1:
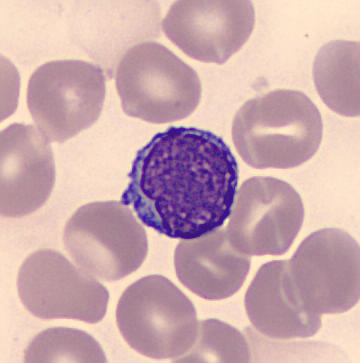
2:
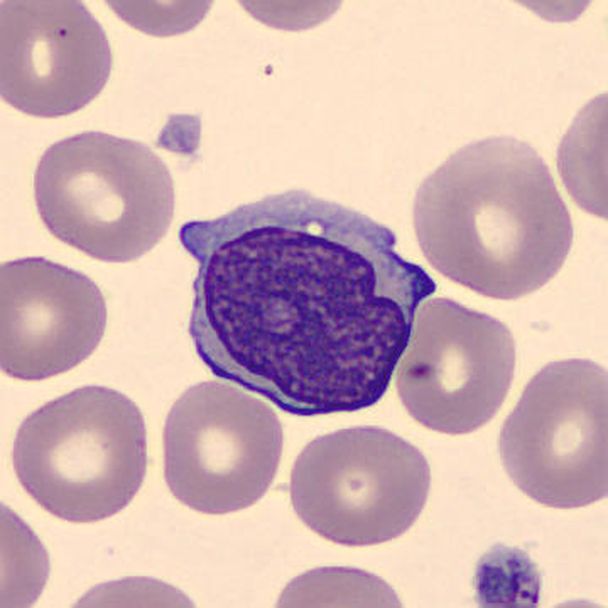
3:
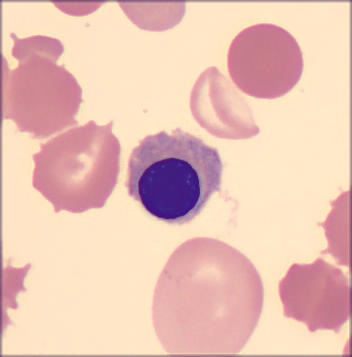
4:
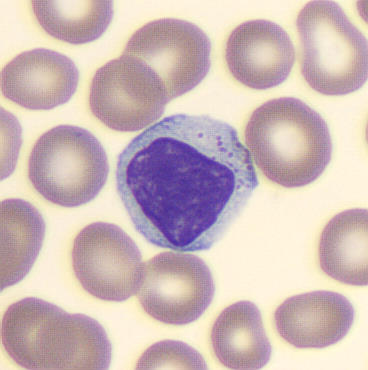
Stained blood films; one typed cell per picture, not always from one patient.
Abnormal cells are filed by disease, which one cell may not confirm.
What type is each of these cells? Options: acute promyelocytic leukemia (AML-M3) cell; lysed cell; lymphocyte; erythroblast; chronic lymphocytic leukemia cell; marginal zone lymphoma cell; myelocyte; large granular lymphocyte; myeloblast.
1: chronic lymphocytic leukemia cell
2: marginal zone lymphoma cell
3: erythroblast
4: large granular lymphocyte